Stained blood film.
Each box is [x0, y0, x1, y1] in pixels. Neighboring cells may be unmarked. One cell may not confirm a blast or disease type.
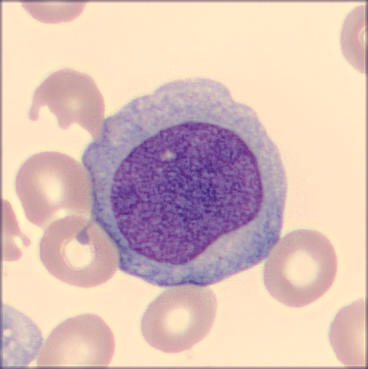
Monoblast: [83, 75, 288, 288]